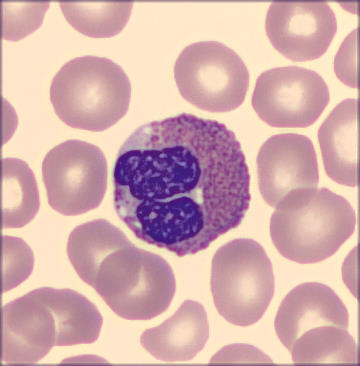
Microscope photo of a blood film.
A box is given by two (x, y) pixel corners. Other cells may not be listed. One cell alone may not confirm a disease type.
(110, 112)-(252, 259): eosinophil